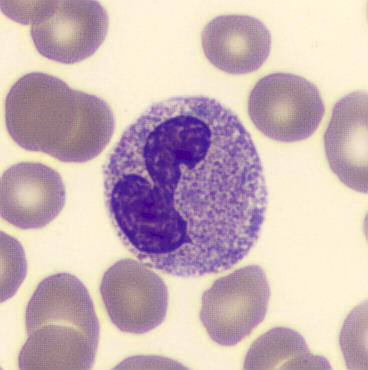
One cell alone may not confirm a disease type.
Microscope photo of a blood film.
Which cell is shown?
Neutrophil.